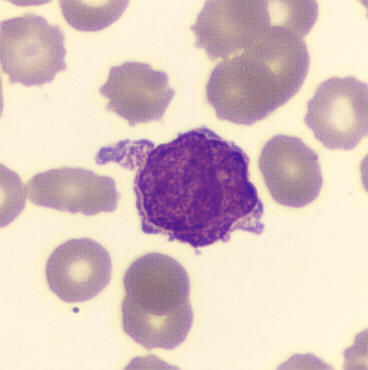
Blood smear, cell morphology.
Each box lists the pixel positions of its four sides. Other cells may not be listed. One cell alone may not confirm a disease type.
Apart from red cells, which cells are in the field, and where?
Acute promyelocytic leukemia (AML-M3) cell: left=134, top=125, right=262, bottom=250